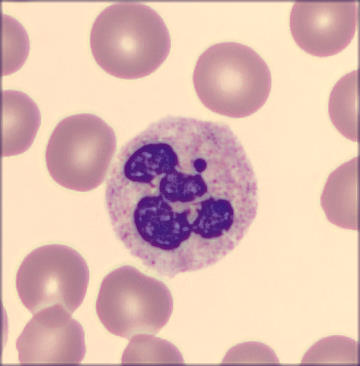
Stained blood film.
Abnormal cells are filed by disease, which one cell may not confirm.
Classified as a neutrophil.